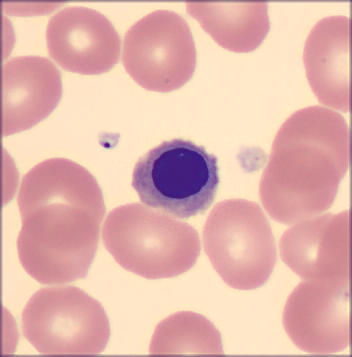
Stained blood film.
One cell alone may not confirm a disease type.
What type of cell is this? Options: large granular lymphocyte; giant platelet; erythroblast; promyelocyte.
Erythroblast.